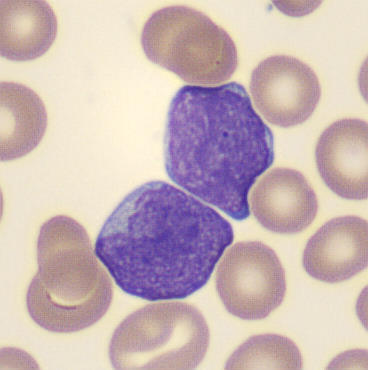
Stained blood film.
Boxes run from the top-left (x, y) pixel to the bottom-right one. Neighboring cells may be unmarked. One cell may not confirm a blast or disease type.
(91, 176) to (234, 302): undifferentiated blast
(161, 74) to (276, 220): undifferentiated blast